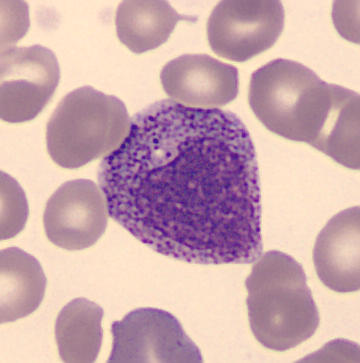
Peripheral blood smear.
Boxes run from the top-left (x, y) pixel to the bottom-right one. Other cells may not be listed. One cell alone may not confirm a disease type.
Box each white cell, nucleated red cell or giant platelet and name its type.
Myelocyte: (96, 99) to (260, 267)